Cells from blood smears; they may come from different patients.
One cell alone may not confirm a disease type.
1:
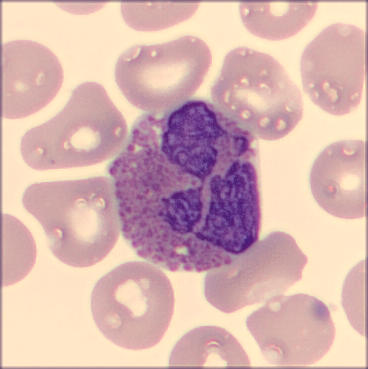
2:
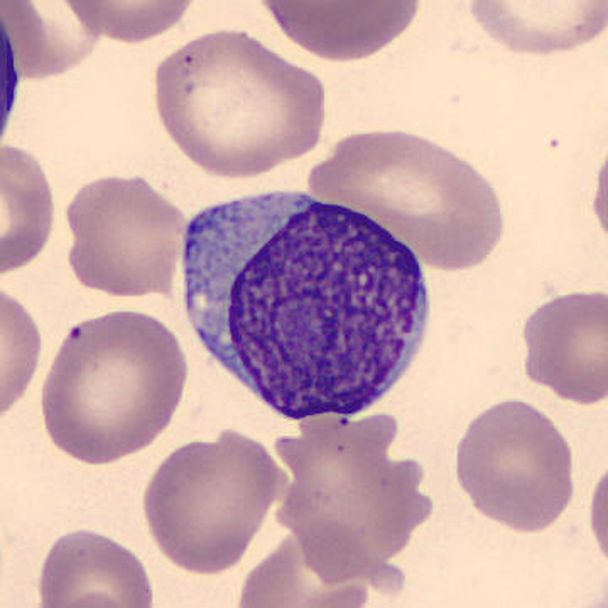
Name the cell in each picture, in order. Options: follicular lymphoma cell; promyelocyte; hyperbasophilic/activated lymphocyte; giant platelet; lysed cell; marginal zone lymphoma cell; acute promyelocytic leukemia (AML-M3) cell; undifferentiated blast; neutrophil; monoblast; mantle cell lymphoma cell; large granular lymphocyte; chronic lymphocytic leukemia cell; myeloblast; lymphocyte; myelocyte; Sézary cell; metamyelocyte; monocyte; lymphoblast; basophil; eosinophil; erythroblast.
1: eosinophil
2: myeloblast